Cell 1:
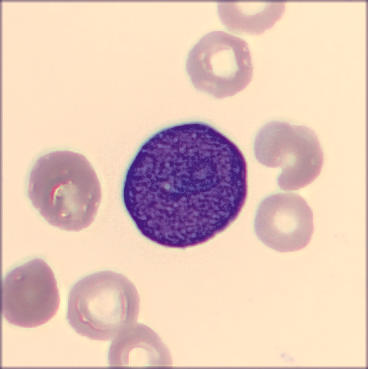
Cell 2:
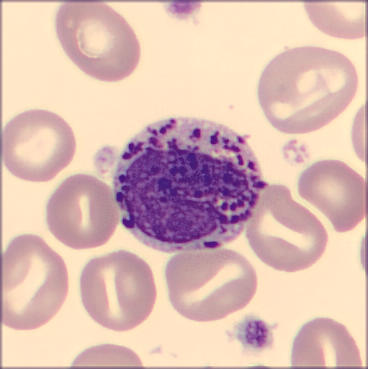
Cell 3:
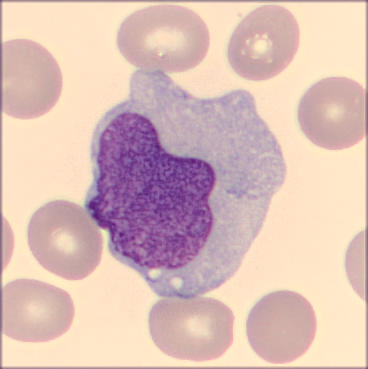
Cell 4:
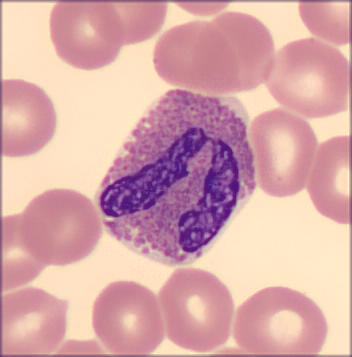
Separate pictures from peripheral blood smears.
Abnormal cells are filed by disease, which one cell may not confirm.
Cell 1: lymphoblast
Cell 2: basophil
Cell 3: monoblast
Cell 4: eosinophil